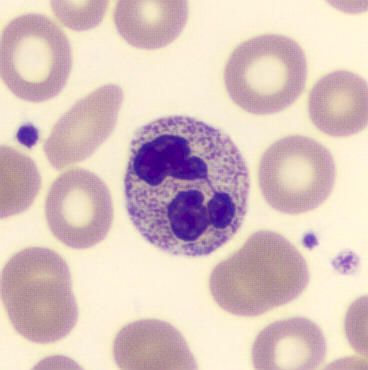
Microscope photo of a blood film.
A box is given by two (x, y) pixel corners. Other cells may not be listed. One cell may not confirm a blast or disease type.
Neutrophil: (122, 112)-(253, 261)